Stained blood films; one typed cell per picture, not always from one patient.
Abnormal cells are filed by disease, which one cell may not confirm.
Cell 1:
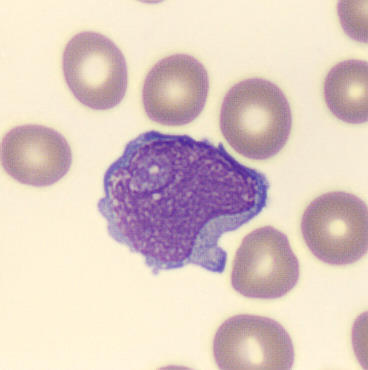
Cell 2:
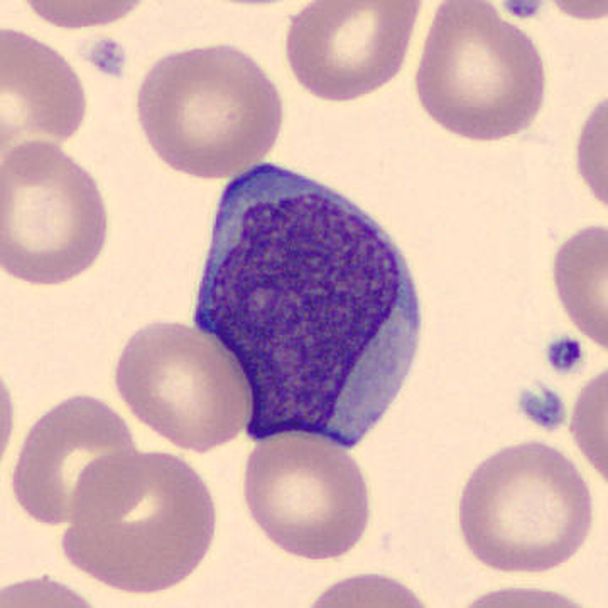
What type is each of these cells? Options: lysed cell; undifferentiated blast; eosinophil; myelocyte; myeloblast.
Cell 1: undifferentiated blast
Cell 2: myeloblast